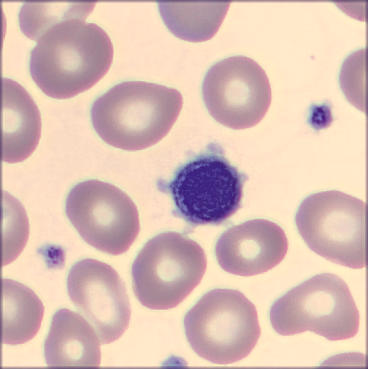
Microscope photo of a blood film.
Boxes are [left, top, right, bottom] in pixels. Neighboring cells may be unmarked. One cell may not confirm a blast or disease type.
Giant platelet: [167, 145, 243, 226]